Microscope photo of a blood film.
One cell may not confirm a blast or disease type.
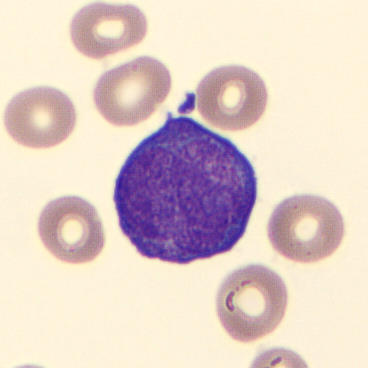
Cell type: acute promyelocytic leukemia (AML-M3) cell.